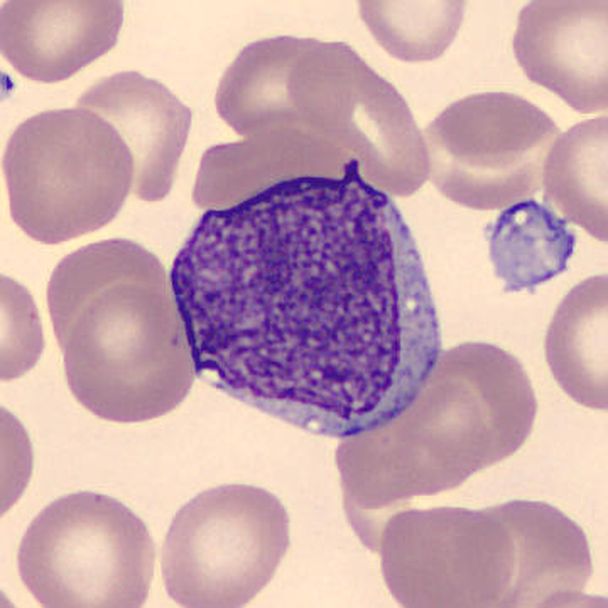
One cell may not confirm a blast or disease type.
Stained blood film.
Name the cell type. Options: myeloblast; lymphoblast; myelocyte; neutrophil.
This is a myeloblast.